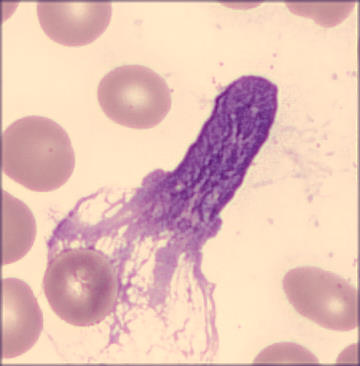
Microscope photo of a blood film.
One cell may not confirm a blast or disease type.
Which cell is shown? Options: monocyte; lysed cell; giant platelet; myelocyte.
This is a lysed cell.